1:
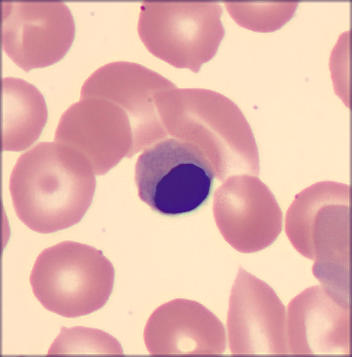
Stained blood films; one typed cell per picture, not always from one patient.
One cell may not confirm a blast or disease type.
Erythroblast.
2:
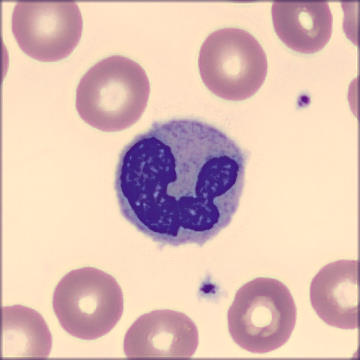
Monocyte.